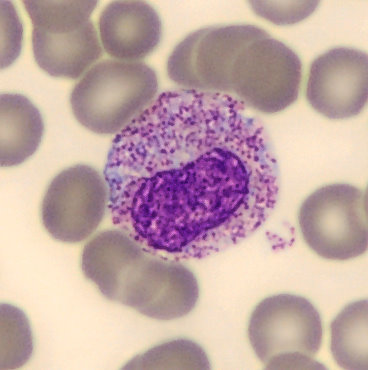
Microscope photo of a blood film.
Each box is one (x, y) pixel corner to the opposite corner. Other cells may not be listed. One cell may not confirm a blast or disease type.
(99, 85) to (283, 261): metamyelocyte